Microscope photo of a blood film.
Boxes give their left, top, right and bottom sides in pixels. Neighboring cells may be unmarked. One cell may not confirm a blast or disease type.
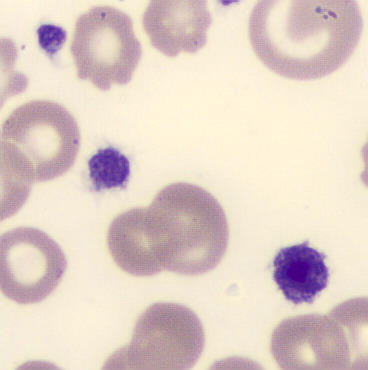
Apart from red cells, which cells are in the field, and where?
Giant platelet: left=269, top=241, right=330, bottom=304